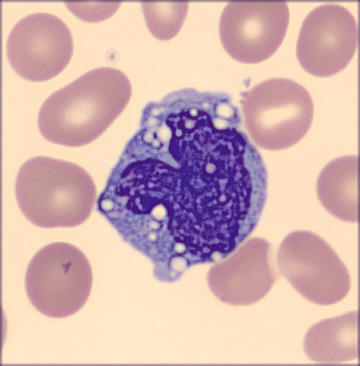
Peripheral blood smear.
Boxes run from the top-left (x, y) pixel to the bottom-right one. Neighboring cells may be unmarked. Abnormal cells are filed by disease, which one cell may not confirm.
(98, 85) to (267, 285): monocyte